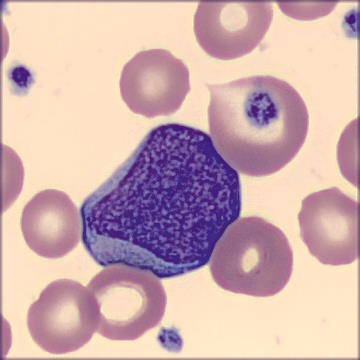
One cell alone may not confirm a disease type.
Microscope photo of a blood film.
The cell is a myeloblast.